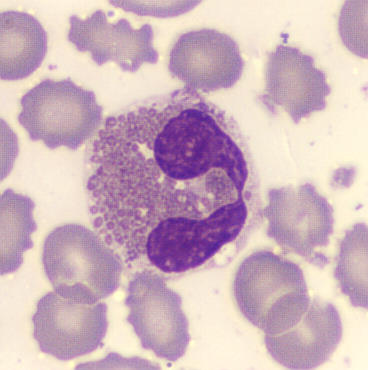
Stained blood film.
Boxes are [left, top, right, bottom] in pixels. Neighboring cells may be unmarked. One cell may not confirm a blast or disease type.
Eosinophil: [83, 86, 261, 280]